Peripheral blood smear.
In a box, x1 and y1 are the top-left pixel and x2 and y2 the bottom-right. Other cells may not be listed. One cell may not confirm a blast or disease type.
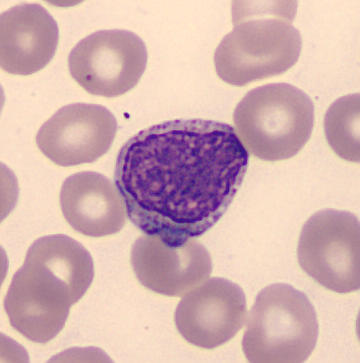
Myelocyte: x1=114 y1=113 x2=249 y2=243